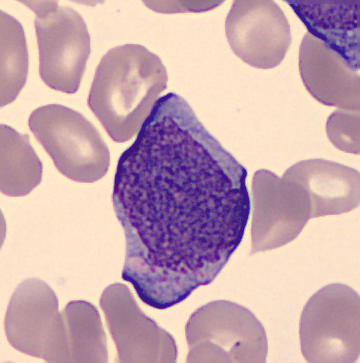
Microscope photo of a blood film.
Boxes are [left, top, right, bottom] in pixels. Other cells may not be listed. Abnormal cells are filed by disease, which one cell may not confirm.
Myeloblast: [109, 90, 250, 310]
Myeloblast: [294, 6, 358, 111]